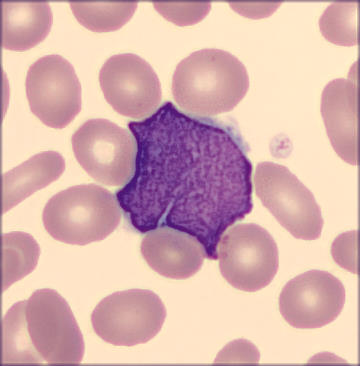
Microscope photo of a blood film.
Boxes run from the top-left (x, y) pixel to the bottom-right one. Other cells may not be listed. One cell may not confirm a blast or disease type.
(114, 100) to (253, 260): lymphoblast